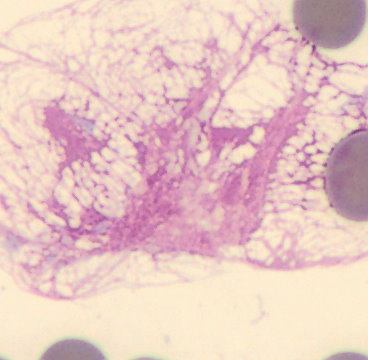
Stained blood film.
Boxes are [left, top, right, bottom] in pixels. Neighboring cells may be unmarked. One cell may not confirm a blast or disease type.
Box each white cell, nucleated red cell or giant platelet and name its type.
Lysed cell: [10, 5, 359, 299]